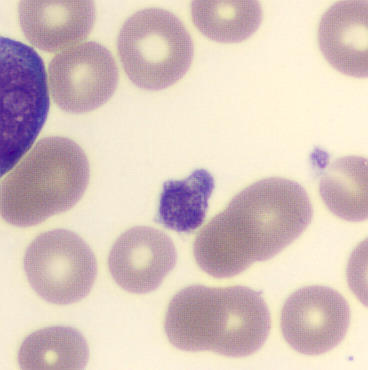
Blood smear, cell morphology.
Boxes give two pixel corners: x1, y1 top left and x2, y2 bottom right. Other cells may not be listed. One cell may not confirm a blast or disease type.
x1=153 y1=169 x2=212 y2=231: giant platelet